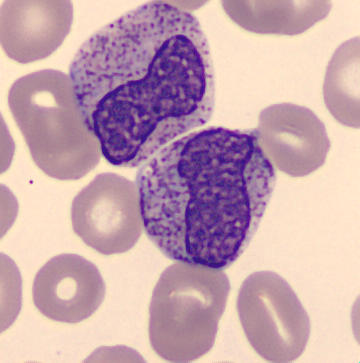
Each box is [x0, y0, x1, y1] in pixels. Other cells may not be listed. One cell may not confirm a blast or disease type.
Peripheral blood smear.
[66, 0, 217, 170]: metamyelocyte
[134, 123, 276, 270]: metamyelocyte